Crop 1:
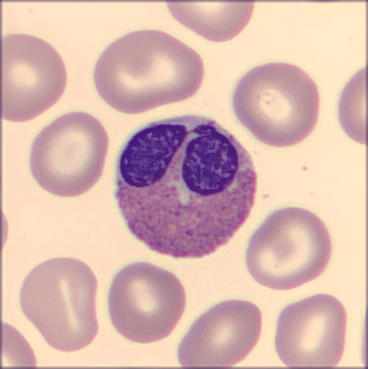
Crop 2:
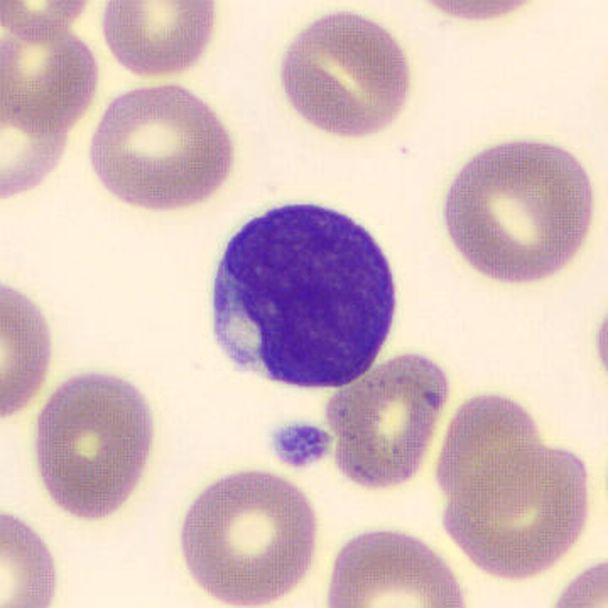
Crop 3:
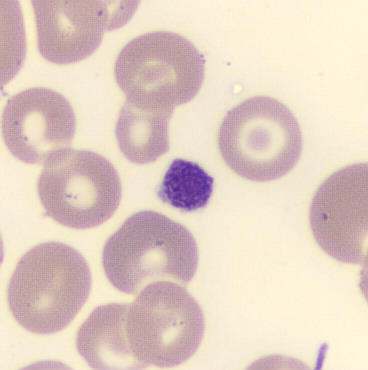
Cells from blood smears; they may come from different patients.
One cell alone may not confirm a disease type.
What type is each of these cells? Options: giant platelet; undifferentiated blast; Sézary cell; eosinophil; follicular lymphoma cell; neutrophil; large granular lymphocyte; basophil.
Crop 1: eosinophil
Crop 2: undifferentiated blast
Crop 3: giant platelet